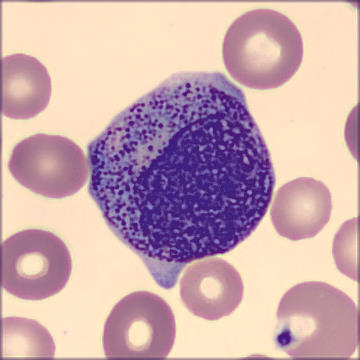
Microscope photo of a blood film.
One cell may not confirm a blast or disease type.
This is a promyelocyte.